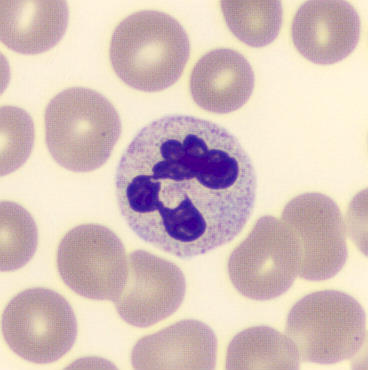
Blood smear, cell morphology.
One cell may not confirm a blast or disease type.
The cell is a neutrophil.